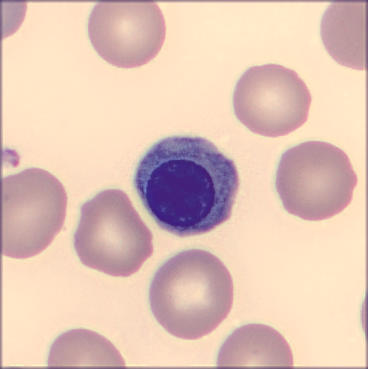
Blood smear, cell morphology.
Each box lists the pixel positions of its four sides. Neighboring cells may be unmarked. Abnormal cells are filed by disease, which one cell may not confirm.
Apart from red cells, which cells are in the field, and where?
Erythroblast: left=133, top=133, right=240, bottom=237